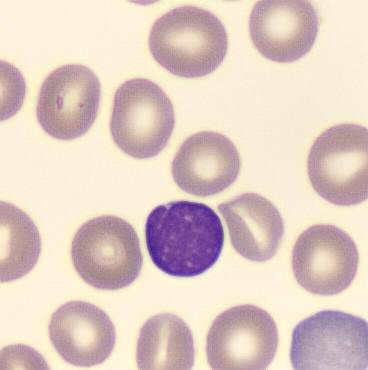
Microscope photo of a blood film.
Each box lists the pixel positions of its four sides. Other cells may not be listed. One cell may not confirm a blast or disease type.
Follicular lymphoma cell: left=141, top=198, right=226, bottom=278